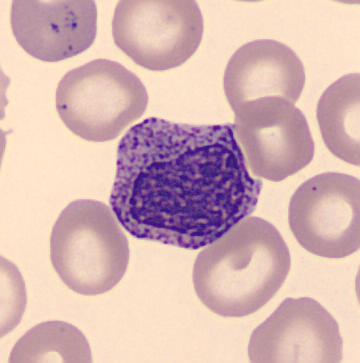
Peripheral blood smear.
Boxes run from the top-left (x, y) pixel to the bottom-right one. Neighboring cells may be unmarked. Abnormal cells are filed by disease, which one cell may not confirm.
Myelocyte: (108, 113) to (260, 252)